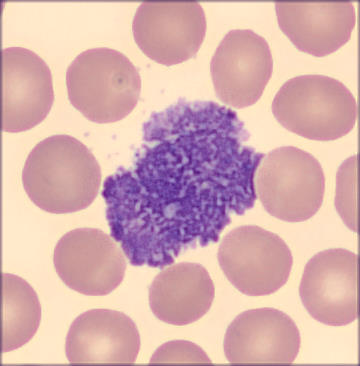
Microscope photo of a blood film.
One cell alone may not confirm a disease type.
Cell type: lysed cell.